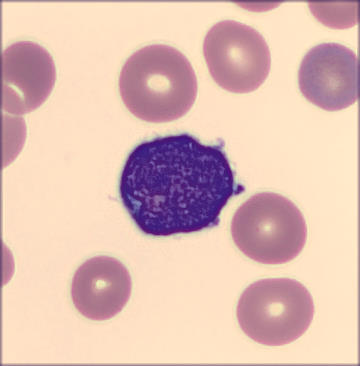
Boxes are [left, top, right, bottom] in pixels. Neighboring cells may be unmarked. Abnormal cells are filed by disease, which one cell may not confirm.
Microscope photo of a blood film.
Lymphoblast: [117, 131, 235, 240]